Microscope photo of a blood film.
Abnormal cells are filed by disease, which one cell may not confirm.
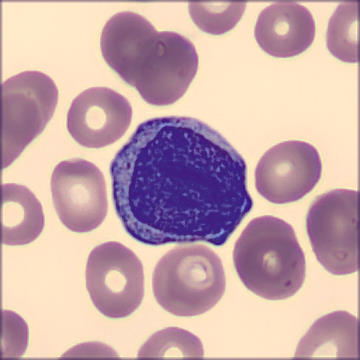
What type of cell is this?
The cell is an acute promyelocytic leukemia (AML-M3) cell.